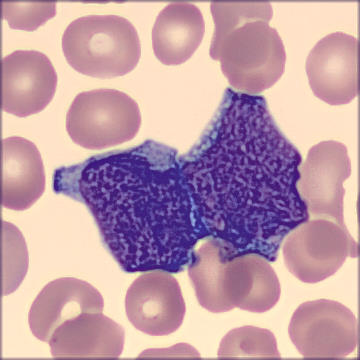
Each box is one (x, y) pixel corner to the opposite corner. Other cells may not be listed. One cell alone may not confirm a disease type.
Blood smear, cell morphology.
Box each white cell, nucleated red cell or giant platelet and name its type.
Lymphoblast: (75, 138) to (203, 275)
Lymphoblast: (179, 87) to (307, 263)